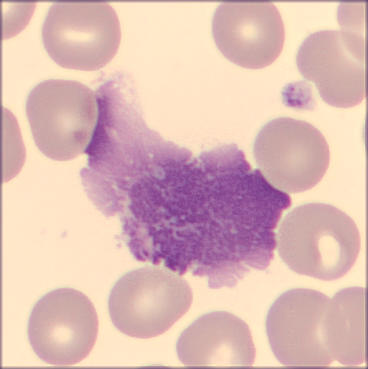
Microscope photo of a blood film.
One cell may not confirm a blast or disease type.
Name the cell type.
Lysed cell.